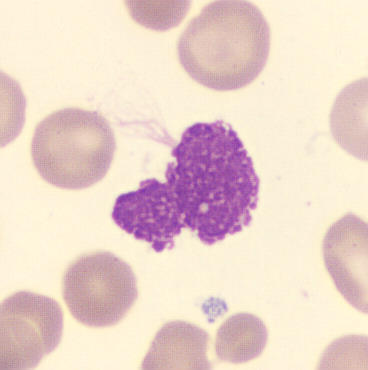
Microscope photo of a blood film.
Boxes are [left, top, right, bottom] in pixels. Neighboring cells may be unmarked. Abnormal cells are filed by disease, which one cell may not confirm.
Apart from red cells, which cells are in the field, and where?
Lysed cell: [102, 115, 252, 255]